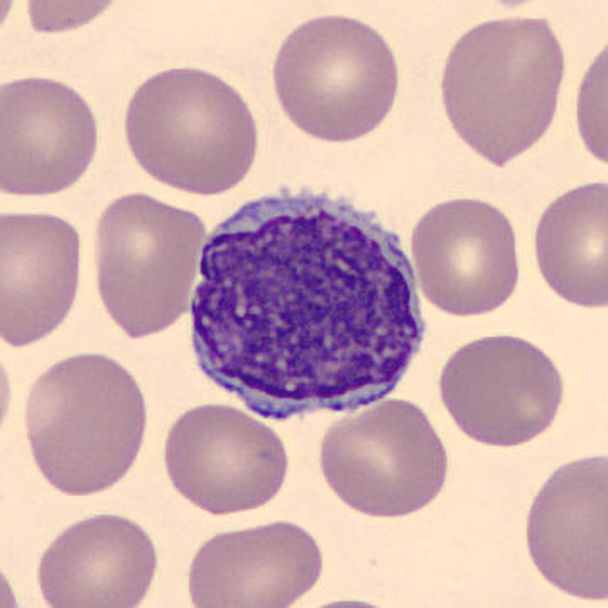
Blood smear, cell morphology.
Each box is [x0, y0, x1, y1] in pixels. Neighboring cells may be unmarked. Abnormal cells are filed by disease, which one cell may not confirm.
Marginal zone lymphoma cell: [188, 182, 425, 423]